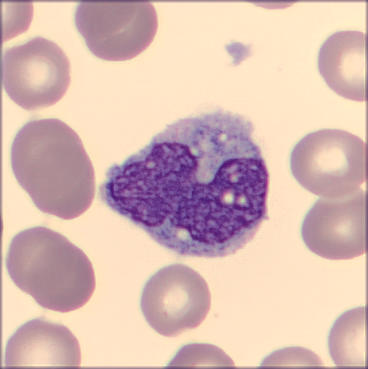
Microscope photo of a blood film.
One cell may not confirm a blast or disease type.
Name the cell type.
Monocyte.